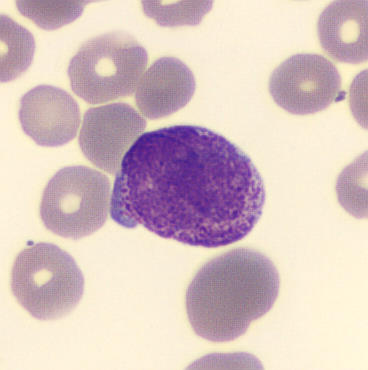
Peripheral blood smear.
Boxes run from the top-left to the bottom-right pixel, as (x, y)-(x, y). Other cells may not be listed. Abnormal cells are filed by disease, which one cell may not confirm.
(109, 122)-(268, 251): acute promyelocytic leukemia (AML-M3) cell